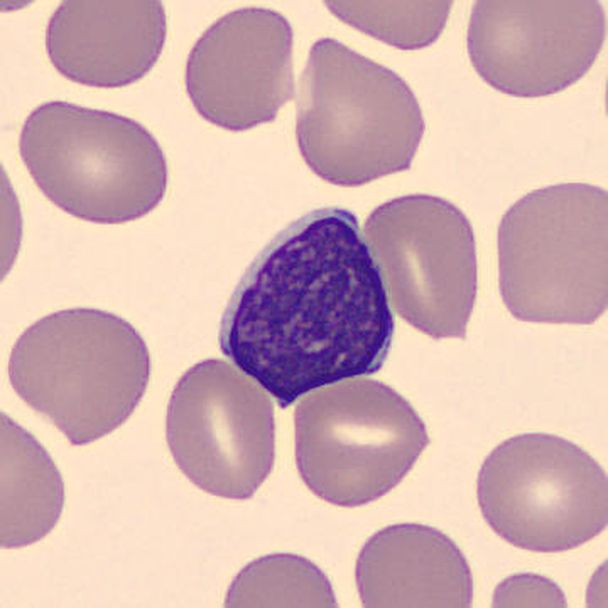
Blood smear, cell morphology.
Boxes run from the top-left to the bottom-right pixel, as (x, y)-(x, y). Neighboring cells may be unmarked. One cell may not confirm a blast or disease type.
Chronic lymphocytic leukemia cell: (218, 202)-(397, 409)